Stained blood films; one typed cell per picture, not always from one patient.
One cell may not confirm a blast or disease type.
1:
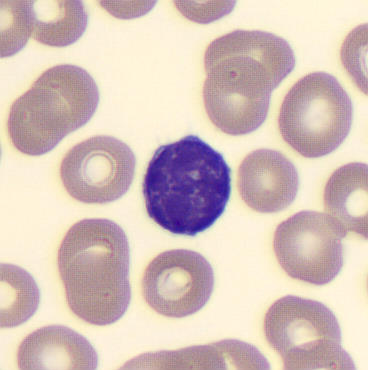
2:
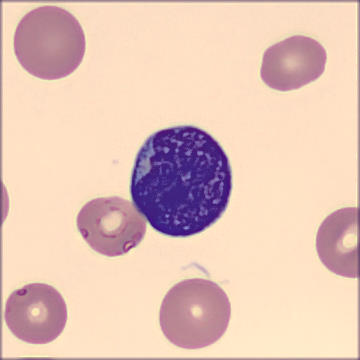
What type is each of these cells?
1: chronic lymphocytic leukemia cell
2: lymphoblast